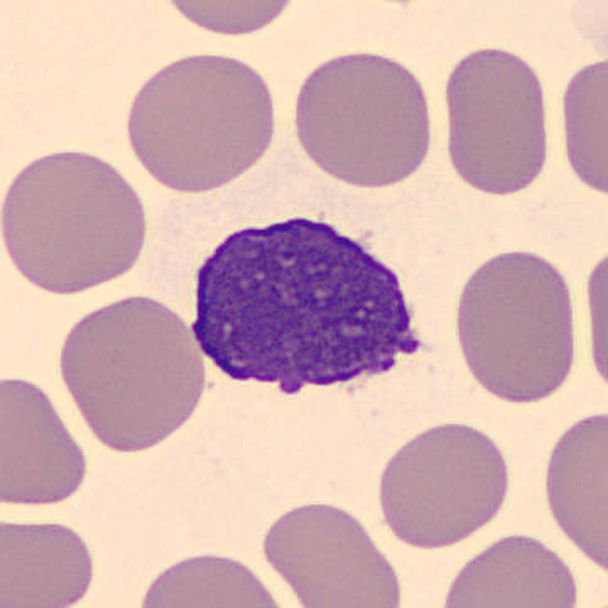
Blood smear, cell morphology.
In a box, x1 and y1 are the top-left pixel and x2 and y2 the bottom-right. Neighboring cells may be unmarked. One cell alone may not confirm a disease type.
x1=190 y1=215 x2=419 y2=395: lysed cell